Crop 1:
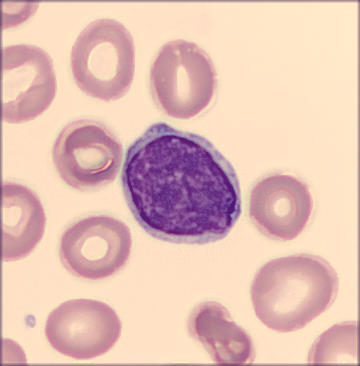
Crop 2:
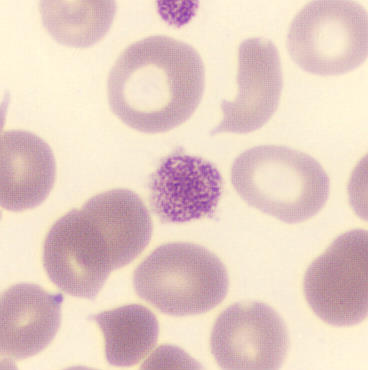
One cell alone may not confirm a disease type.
Cells from blood smears; they may come from different patients.
Crop 1: chronic lymphocytic leukemia cell
Crop 2: giant platelet